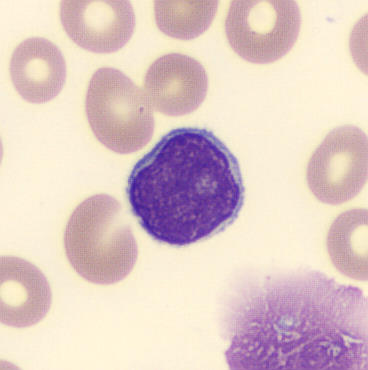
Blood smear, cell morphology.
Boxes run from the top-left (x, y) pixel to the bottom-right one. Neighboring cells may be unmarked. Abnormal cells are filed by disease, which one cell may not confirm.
Mantle cell lymphoma cell: (125, 124) to (247, 250)
Lysed cell: (190, 267) to (368, 370)